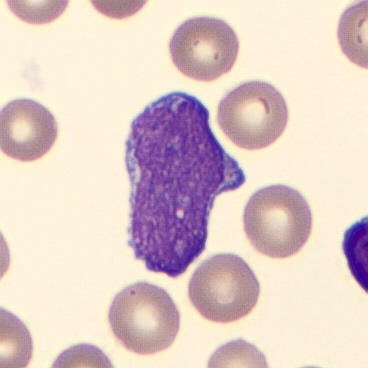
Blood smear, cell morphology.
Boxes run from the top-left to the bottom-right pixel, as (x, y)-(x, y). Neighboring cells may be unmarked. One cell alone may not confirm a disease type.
Myeloblast: (119, 87)-(244, 280)